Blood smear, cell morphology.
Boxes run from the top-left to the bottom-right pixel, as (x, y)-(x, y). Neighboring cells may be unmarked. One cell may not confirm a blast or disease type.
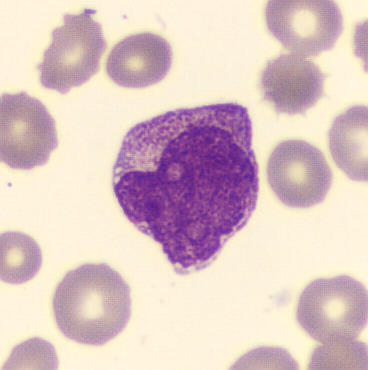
(109, 101)-(263, 276): acute promyelocytic leukemia (AML-M3) cell